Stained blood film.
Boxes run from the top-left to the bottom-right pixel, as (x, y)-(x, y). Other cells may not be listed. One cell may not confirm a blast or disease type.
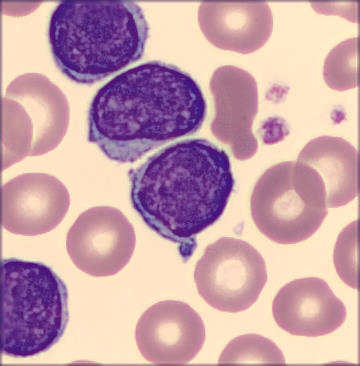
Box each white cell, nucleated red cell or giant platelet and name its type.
4 cells are marked: chronic lymphocytic leukemia cell (4).
Chronic lymphocytic leukemia cell: (0, 255)-(71, 362)
Chronic lymphocytic leukemia cell: (47, 0)-(147, 83)
Chronic lymphocytic leukemia cell: (86, 59)-(206, 166)
Chronic lymphocytic leukemia cell: (129, 138)-(234, 242)